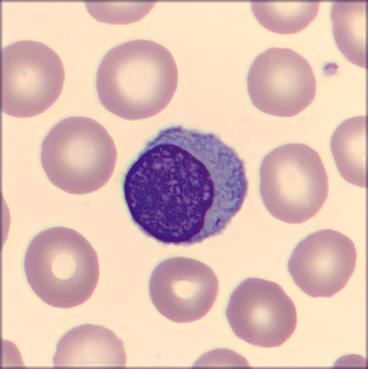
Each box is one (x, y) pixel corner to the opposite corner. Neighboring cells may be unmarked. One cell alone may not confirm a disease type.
Peripheral blood smear.
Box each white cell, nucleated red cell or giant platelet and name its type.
Lymphocyte: (120, 124) to (248, 247)